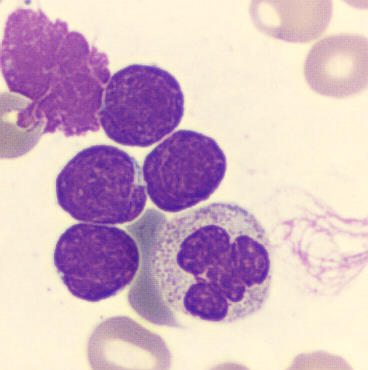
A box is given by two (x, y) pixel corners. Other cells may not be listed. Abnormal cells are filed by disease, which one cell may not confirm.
Blood smear, cell morphology.
Lysed cell: (6, 10)-(183, 121)
Follicular lymphoma cell: (52, 144)-(147, 224)
Follicular lymphoma cell: (54, 231)-(131, 301)
Follicular lymphoma cell: (99, 62)-(185, 147)
Follicular lymphoma cell: (140, 127)-(229, 212)
Neutrophil: (150, 185)-(283, 330)
6 cells are marked: follicular lymphoma cell (4), lysed cell (1) and neutrophil (1).